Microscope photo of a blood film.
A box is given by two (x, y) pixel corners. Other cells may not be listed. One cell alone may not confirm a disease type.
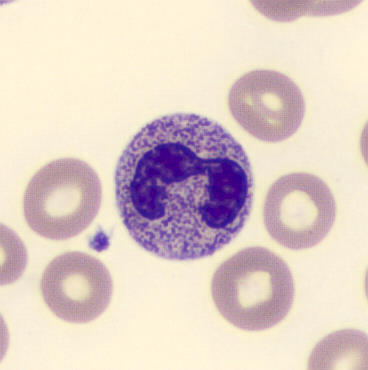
(112, 110)-(257, 264): neutrophil